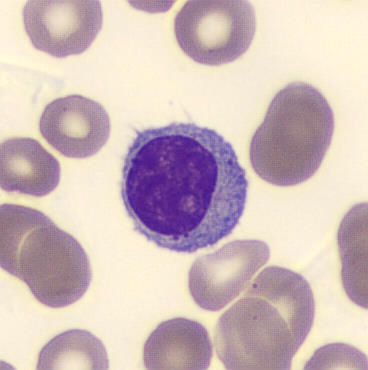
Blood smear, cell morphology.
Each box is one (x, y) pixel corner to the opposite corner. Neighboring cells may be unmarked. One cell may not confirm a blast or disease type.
(117, 119) to (251, 256): large granular lymphocyte